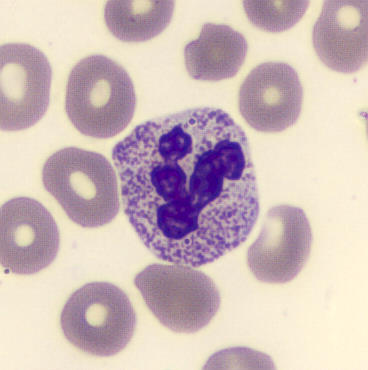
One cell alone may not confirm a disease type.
Stained blood film.
Neutrophil.